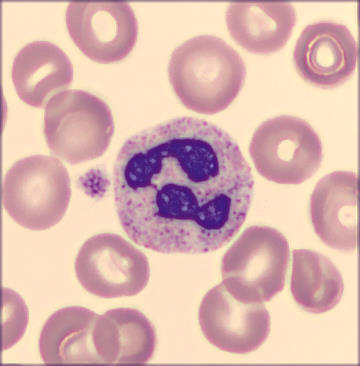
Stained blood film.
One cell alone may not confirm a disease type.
Cell type: neutrophil.